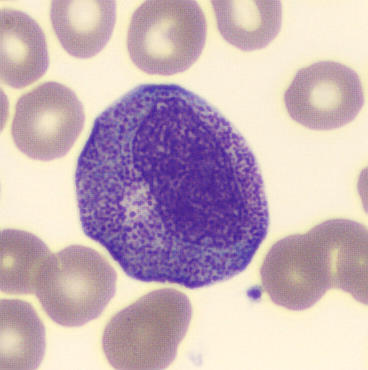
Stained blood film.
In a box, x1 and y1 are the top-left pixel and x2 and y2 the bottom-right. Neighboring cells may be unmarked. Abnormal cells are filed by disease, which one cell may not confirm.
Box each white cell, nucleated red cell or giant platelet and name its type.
Promyelocyte: x1=75 y1=80 x2=268 y2=289